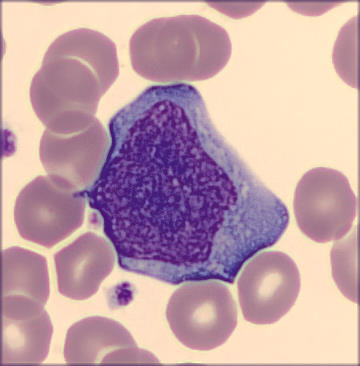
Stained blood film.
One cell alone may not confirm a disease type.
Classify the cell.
Hyperbasophilic/activated lymphocyte.